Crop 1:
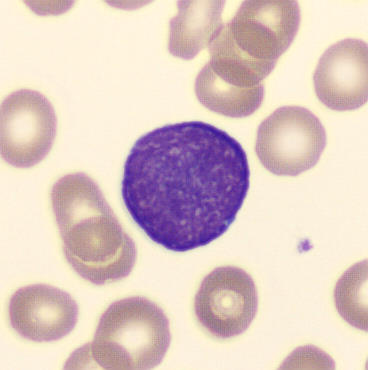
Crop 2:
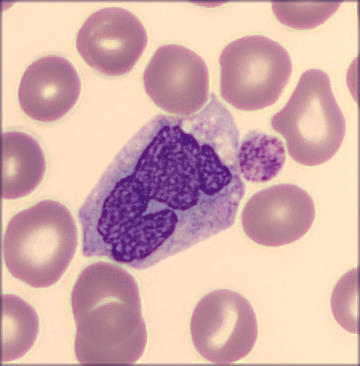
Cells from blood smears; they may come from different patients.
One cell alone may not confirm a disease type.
Crop 1: mantle cell lymphoma cell
Crop 2: monocyte